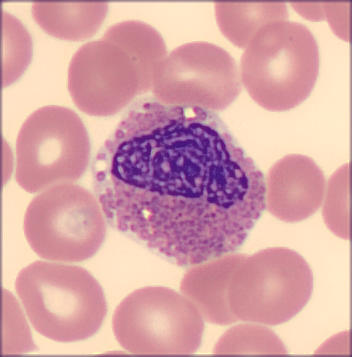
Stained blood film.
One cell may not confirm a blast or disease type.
Eosinophil.